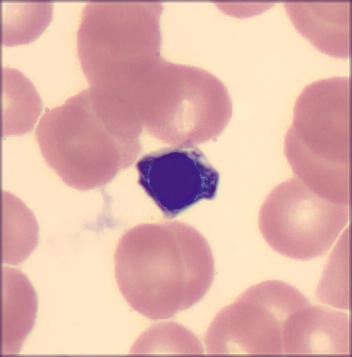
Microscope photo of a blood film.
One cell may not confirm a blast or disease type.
Erythroblast.